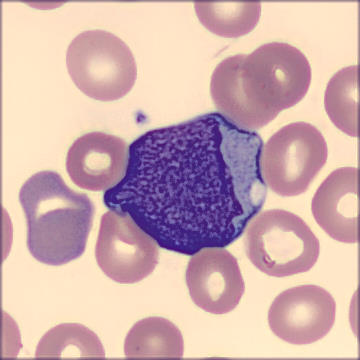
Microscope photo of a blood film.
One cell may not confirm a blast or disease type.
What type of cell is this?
Myeloblast.